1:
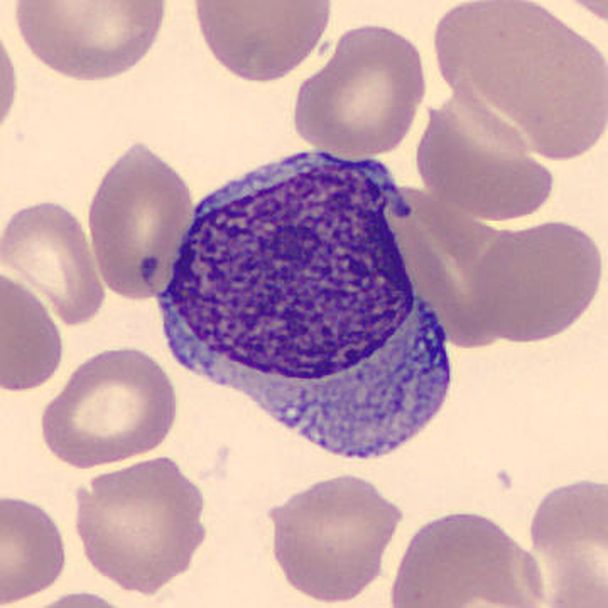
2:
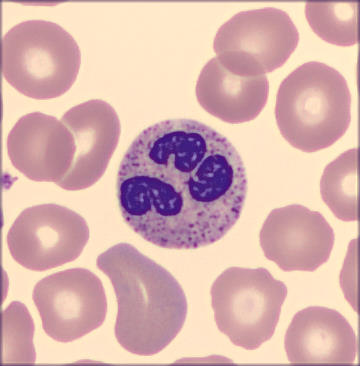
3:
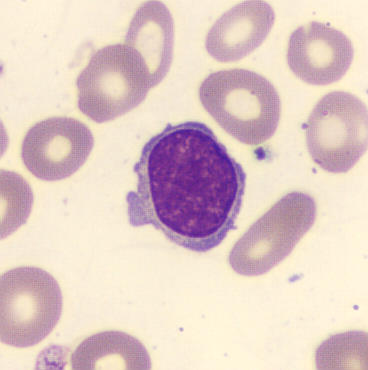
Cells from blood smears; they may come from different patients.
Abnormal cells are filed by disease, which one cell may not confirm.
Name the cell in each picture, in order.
1: monoblast
2: neutrophil
3: lymphocyte